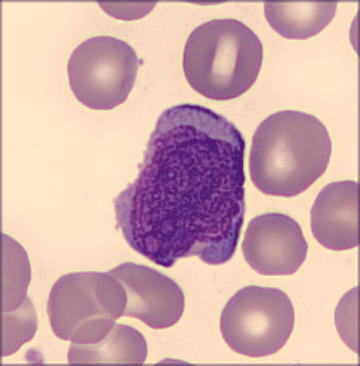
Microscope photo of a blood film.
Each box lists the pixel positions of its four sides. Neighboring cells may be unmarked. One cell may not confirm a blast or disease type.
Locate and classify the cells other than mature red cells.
Acute promyelocytic leukemia (AML-M3) cell: left=114, top=105, right=250, bottom=265